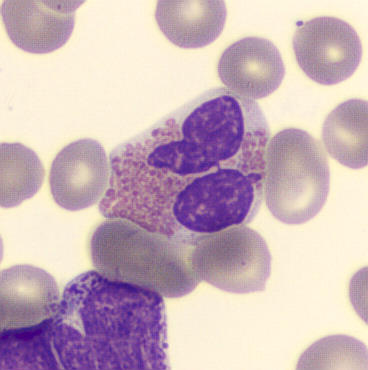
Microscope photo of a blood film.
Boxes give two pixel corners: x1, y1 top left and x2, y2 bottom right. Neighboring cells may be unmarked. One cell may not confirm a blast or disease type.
x1=97 y1=85 x2=269 y2=258: eosinophil